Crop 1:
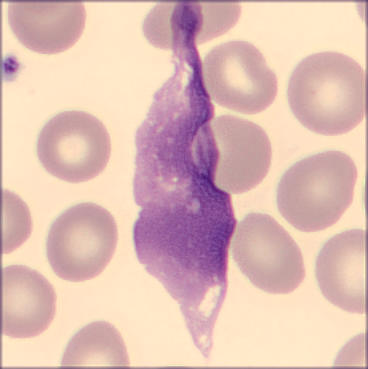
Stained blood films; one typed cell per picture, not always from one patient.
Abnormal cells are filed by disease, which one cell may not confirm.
Lysed cell.
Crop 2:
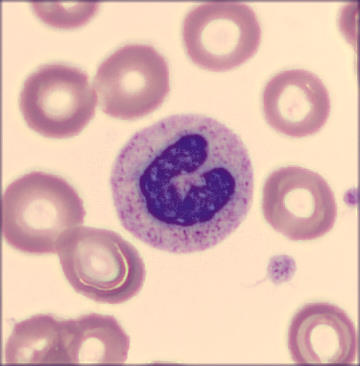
Neutrophil.